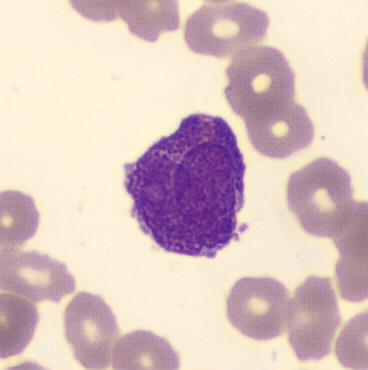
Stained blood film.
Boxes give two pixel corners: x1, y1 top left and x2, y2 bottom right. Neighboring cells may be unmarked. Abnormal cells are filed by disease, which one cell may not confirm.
Acute promyelocytic leukemia (AML-M3) cell: x1=123 y1=111 x2=250 y2=261